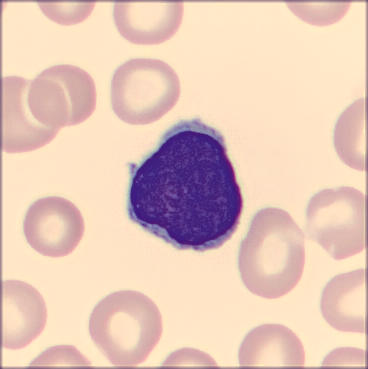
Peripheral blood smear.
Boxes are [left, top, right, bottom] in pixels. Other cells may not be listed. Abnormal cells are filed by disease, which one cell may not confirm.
Sézary cell: [125, 118, 244, 252]